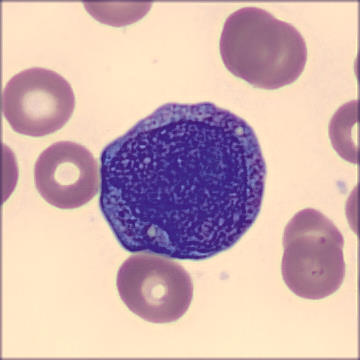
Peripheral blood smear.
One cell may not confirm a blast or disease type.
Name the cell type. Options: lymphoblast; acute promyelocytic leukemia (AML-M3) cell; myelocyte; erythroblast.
Acute promyelocytic leukemia (AML-M3) cell.